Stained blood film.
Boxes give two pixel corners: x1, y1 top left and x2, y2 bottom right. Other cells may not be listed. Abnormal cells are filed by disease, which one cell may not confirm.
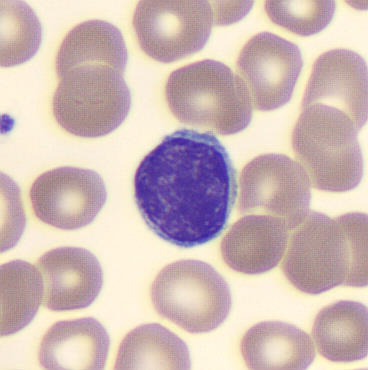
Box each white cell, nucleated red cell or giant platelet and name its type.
Chronic lymphocytic leukemia cell: x1=131 y1=125 x2=240 y2=248